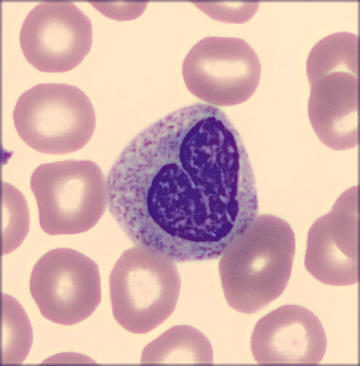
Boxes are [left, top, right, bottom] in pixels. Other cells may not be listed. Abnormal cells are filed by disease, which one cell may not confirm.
Blood smear, cell morphology.
[105, 104, 258, 263]: metamyelocyte